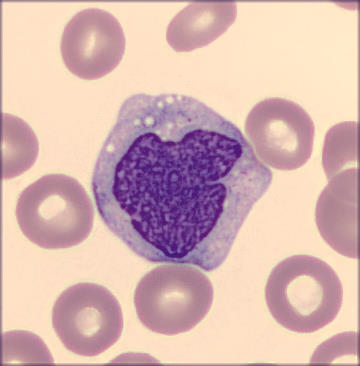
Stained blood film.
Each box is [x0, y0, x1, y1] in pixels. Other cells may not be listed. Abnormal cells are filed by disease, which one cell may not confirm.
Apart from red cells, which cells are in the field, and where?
Monocyte: [91, 88, 268, 274]